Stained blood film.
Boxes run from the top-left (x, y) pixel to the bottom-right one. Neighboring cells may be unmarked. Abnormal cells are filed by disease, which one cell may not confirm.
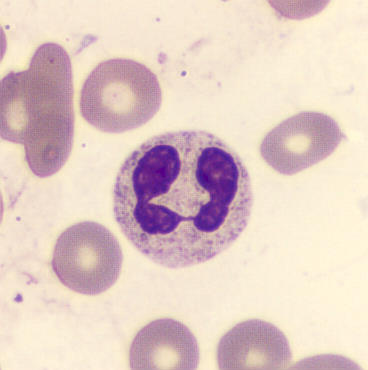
Neutrophil: (110, 125) to (253, 269)